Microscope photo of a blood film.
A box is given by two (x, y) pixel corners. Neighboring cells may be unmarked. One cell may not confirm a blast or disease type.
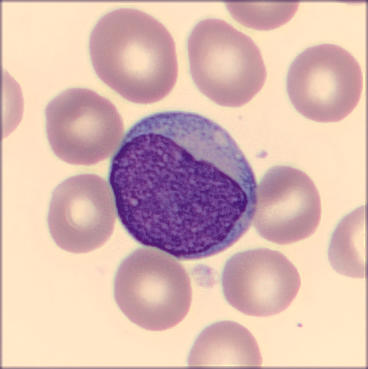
Myeloblast: (104, 110)-(258, 261)